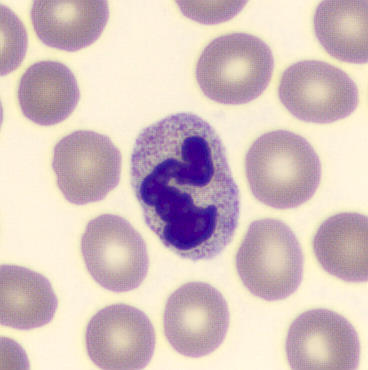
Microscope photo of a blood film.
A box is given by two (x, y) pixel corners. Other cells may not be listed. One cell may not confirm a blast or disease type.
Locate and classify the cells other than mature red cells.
Neutrophil: (128, 109)-(243, 262)